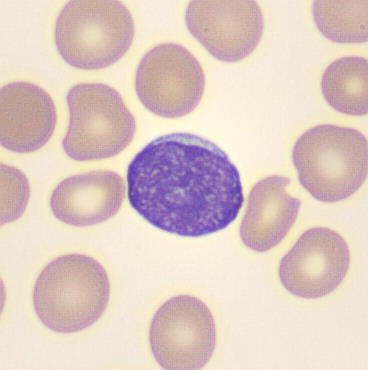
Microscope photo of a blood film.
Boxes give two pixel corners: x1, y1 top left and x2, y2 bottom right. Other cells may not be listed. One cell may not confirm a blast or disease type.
x1=126 y1=126 x2=245 y2=241: undifferentiated blast